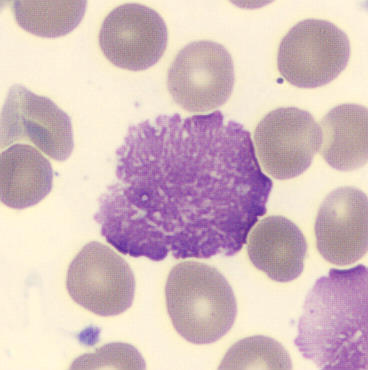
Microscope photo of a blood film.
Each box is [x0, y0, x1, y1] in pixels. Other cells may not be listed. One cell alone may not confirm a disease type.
[93, 105, 270, 262]: lysed cell